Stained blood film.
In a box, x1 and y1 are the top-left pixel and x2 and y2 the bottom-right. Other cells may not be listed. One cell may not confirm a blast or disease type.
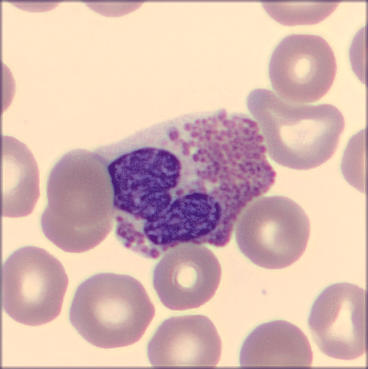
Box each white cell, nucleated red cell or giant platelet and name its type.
Eosinophil: x1=100 y1=108 x2=276 y2=261